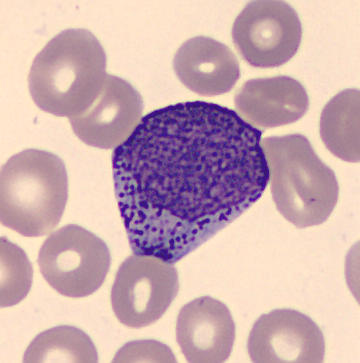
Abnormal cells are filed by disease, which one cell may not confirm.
Microscope photo of a blood film.
Cell type: promyelocyte.